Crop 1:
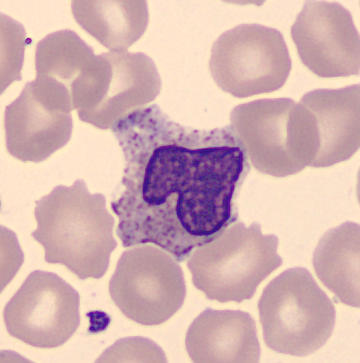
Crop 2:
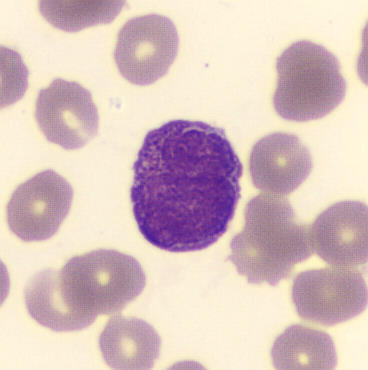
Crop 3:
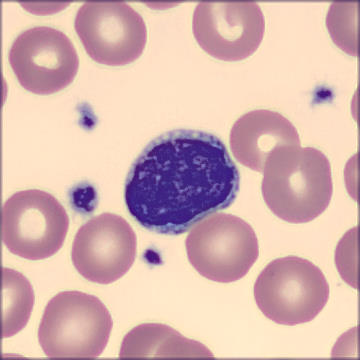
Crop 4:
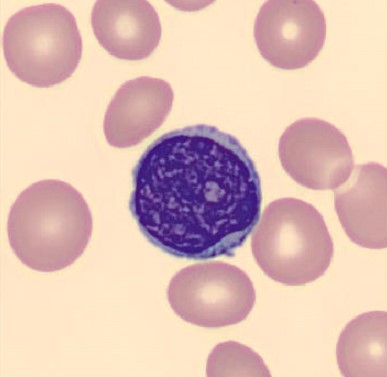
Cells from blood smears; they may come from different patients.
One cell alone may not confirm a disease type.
Crop 1: metamyelocyte
Crop 2: acute promyelocytic leukemia (AML-M3) cell
Crop 3: chronic lymphocytic leukemia cell
Crop 4: mantle cell lymphoma cell